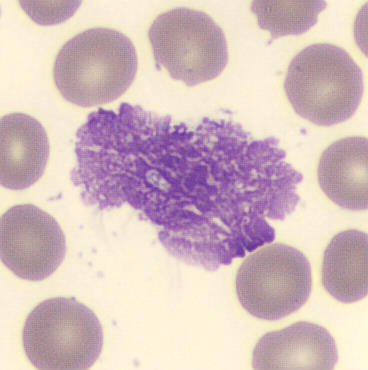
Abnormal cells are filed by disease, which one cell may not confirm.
Microscope photo of a blood film.
This is a lysed cell.